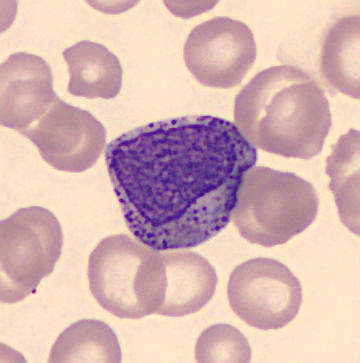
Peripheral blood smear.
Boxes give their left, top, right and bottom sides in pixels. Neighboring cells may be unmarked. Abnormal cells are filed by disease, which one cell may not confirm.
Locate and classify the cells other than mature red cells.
Promyelocyte: left=102, top=112, right=254, bottom=252